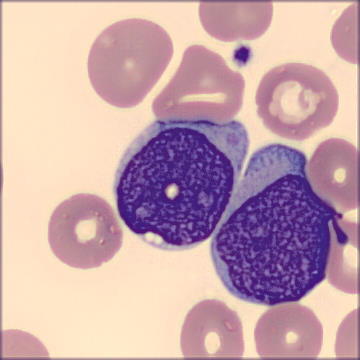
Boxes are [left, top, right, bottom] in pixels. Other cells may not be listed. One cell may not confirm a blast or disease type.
Stained blood film.
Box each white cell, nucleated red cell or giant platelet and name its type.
Undifferentiated blast: [111, 114, 248, 253]
Undifferentiated blast: [210, 141, 333, 307]